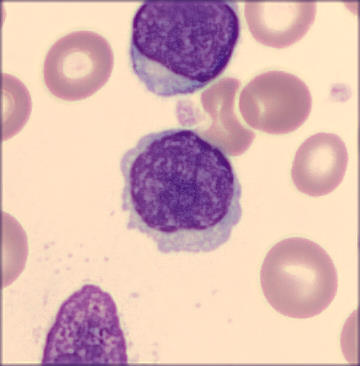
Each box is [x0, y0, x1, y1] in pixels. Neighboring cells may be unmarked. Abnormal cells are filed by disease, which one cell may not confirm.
Blood smear, cell morphology.
[41, 268, 117, 366]: lysed cell
[119, 126, 243, 256]: chronic lymphocytic leukemia cell
[125, 0, 241, 97]: chronic lymphocytic leukemia cell
3 cells are marked: chronic lymphocytic leukemia cell (2) and lysed cell (1).